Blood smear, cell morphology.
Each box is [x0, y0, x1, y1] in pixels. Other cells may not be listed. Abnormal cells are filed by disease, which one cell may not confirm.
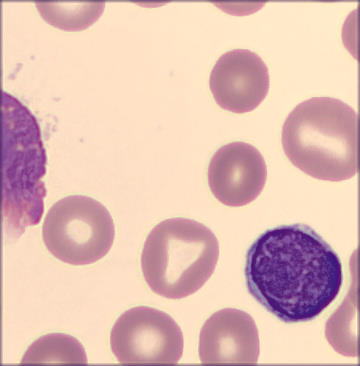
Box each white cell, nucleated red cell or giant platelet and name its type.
Chronic lymphocytic leukemia cell: [243, 222, 342, 321]